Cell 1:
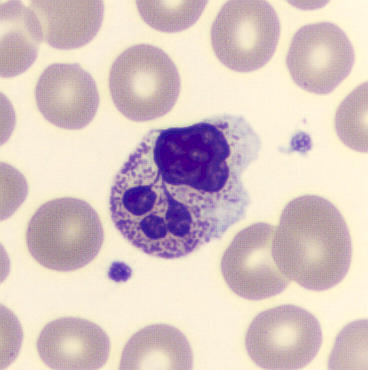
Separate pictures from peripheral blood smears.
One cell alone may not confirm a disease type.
Neutrophil.
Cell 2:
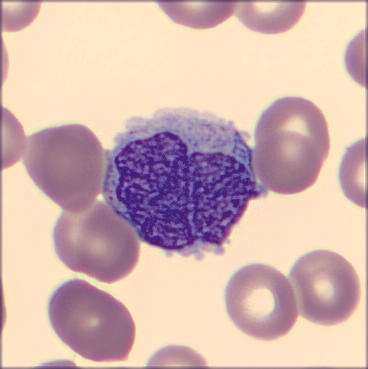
Monocyte.